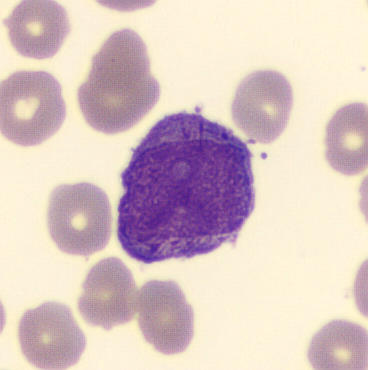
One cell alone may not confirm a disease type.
Peripheral blood smear.
The cell is an acute promyelocytic leukemia (AML-M3) cell.